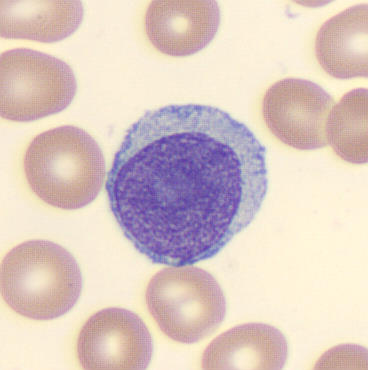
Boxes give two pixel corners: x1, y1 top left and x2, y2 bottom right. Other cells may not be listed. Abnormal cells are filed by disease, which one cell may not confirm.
Stained blood film.
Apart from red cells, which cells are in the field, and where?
Mantle cell lymphoma cell: x1=103 y1=99 x2=271 y2=268